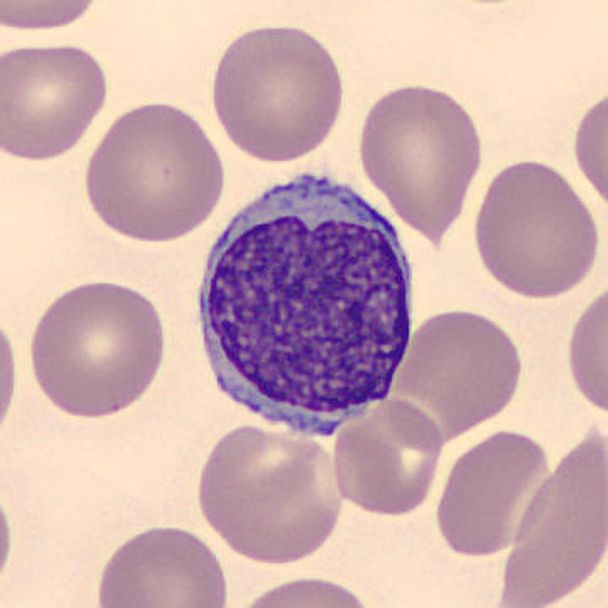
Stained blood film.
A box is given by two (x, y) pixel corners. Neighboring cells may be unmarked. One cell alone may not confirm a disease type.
Marginal zone lymphoma cell: (196, 173)-(418, 435)